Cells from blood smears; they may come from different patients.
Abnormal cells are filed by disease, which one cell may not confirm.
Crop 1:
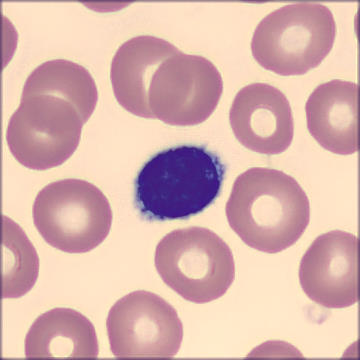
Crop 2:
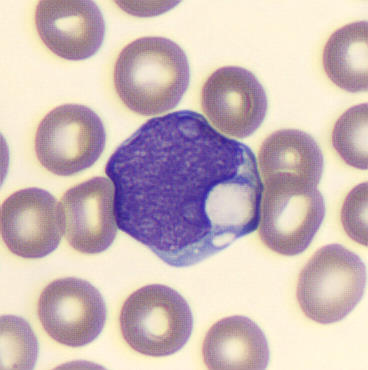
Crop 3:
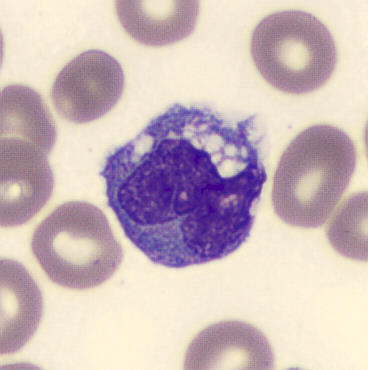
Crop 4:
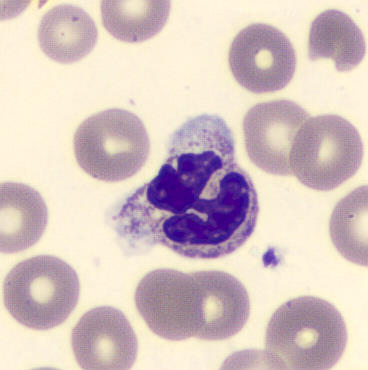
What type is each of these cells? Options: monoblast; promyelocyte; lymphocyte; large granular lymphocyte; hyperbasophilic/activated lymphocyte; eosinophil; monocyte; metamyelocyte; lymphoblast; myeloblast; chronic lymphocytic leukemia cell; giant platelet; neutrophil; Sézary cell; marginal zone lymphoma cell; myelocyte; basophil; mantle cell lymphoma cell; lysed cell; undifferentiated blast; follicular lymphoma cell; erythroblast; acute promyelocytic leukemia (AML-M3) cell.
Crop 1: chronic lymphocytic leukemia cell
Crop 2: myeloblast
Crop 3: monocyte
Crop 4: neutrophil